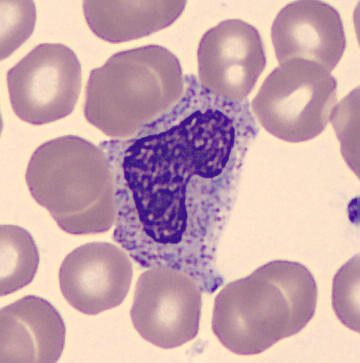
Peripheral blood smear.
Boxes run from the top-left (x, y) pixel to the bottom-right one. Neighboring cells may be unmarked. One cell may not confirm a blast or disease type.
(107, 75) to (255, 295): metamyelocyte